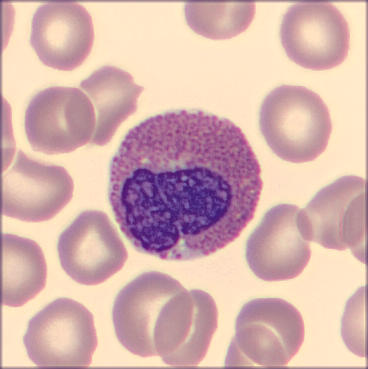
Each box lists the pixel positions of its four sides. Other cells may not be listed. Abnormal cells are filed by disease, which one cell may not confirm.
Peripheral blood smear.
Eosinophil: left=107, top=106, right=263, bottom=260